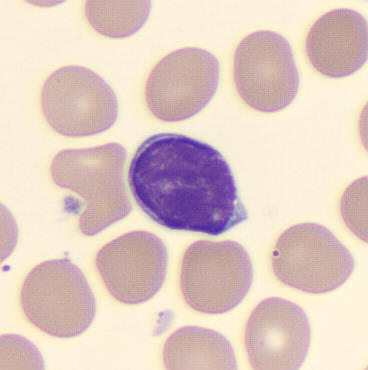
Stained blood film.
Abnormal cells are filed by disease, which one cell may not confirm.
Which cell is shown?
Chronic lymphocytic leukemia cell.